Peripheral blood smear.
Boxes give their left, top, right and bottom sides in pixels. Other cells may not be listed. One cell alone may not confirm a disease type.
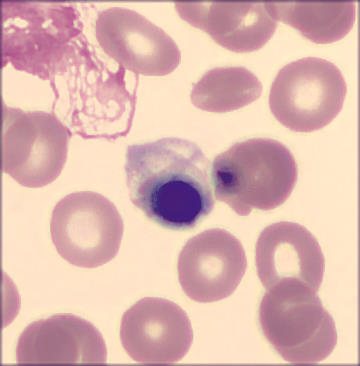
Erythroblast: left=124, top=134, right=213, bottom=229